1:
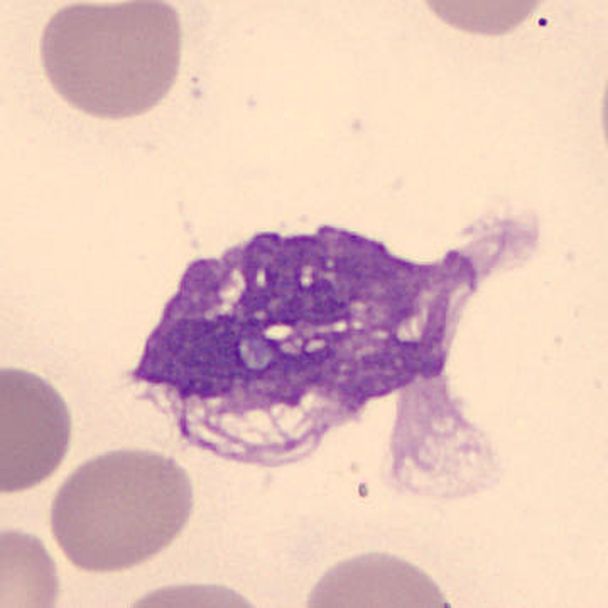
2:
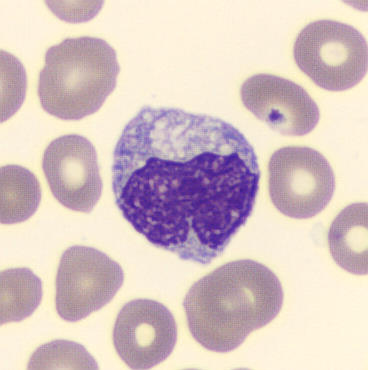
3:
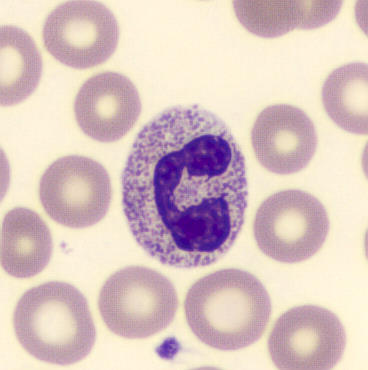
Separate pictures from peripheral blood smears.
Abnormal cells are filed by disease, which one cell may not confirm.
1: lysed cell
2: monocyte
3: neutrophil